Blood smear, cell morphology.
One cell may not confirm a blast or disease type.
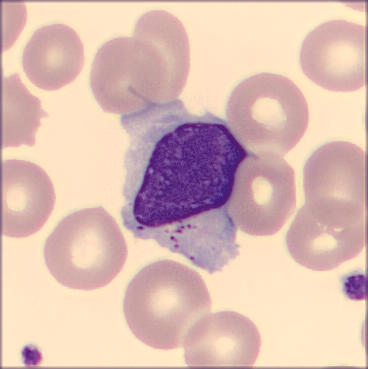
Classified as a large granular lymphocyte.